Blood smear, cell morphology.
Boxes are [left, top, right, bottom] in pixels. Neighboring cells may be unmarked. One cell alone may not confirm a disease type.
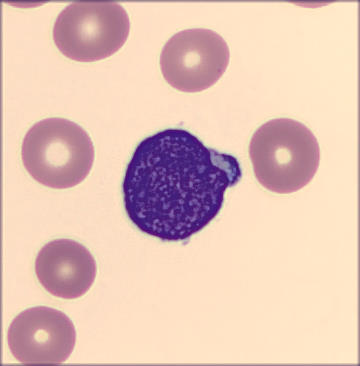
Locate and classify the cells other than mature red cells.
Lymphoblast: [120, 124, 235, 243]